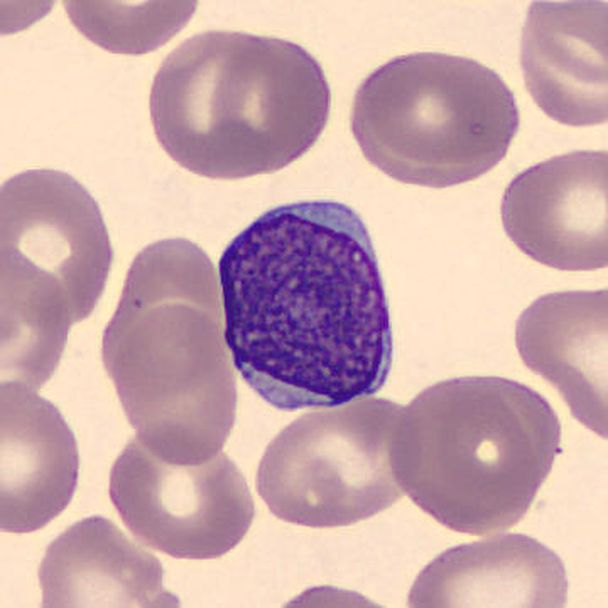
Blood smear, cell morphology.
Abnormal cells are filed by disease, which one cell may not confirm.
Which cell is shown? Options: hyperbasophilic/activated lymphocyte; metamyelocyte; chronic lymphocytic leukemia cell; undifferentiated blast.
Undifferentiated blast.